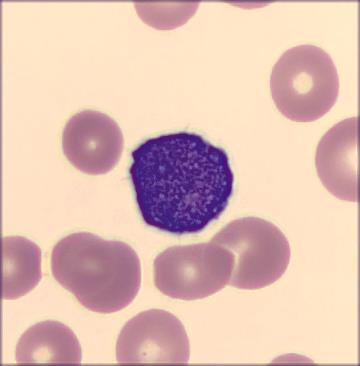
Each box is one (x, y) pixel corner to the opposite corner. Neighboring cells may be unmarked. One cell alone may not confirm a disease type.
Peripheral blood smear.
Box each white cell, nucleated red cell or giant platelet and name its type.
Lymphoblast: (127, 127) to (235, 236)